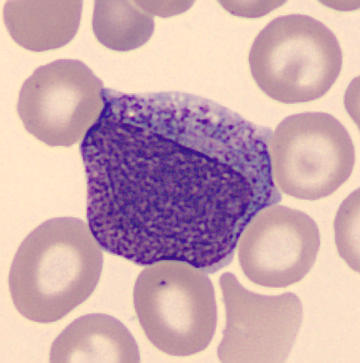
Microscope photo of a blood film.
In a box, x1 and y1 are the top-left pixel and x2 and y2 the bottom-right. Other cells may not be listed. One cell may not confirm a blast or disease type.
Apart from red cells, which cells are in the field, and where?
Promyelocyte: x1=77 y1=84 x2=279 y2=274